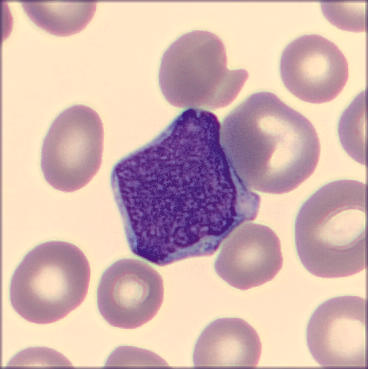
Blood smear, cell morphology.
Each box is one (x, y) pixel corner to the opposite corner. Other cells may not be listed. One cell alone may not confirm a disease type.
(107, 108) to (253, 266): myeloblast